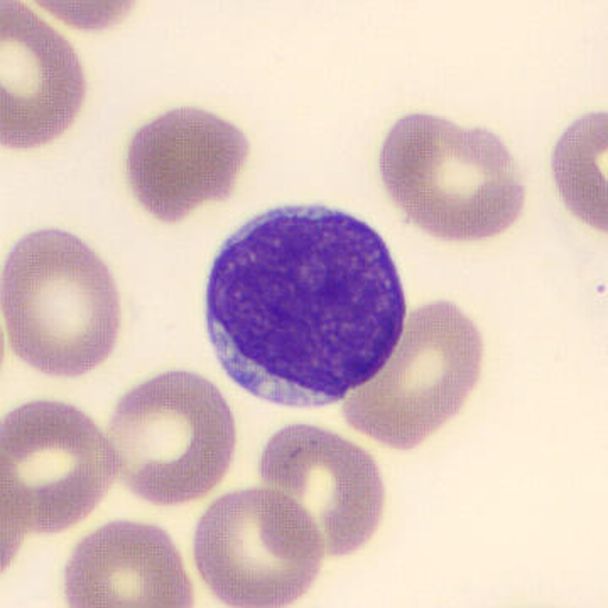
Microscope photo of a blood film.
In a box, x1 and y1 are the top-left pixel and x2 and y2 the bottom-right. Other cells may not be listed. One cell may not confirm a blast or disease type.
Undifferentiated blast: x1=199 y1=201 x2=409 y2=409